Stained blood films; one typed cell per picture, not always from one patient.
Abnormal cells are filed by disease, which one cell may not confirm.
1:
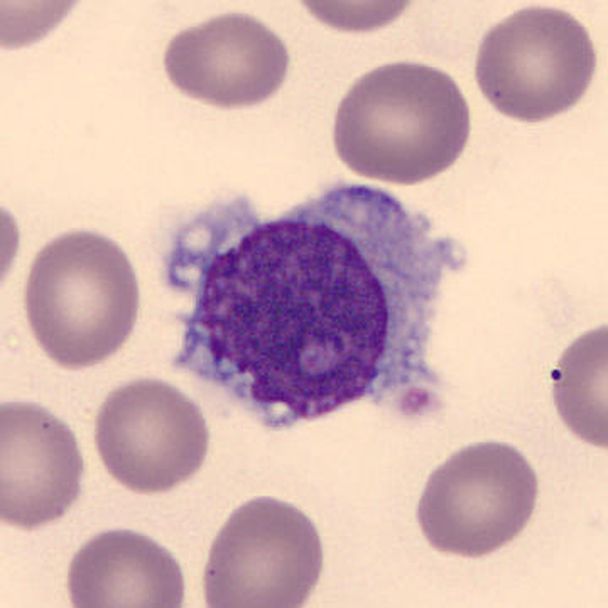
Marginal zone lymphoma cell.
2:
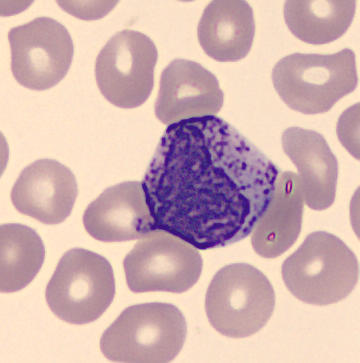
Myelocyte.